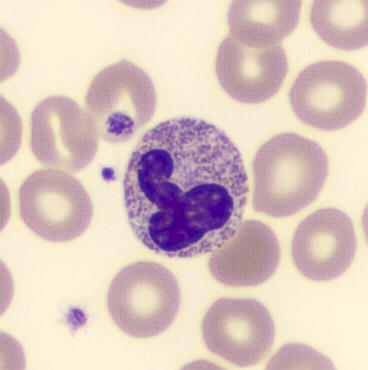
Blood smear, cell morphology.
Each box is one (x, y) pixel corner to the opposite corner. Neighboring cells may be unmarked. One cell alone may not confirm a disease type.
Neutrophil: (121, 115) to (250, 260)